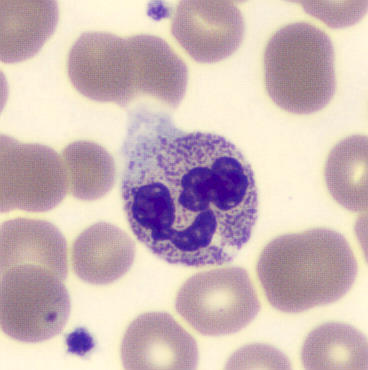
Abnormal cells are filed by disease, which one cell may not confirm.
Blood smear, cell morphology.
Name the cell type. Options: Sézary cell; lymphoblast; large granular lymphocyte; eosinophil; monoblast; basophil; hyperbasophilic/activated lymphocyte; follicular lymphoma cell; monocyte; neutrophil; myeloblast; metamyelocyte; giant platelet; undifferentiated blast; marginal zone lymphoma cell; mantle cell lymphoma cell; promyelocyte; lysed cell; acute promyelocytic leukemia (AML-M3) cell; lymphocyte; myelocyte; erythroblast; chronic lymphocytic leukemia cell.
Neutrophil.